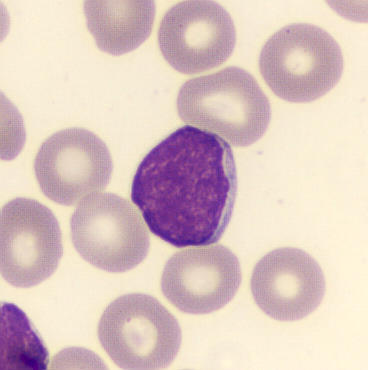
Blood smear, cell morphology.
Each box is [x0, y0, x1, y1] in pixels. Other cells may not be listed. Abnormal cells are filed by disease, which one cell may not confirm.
[129, 123, 240, 248]: mantle cell lymphoma cell